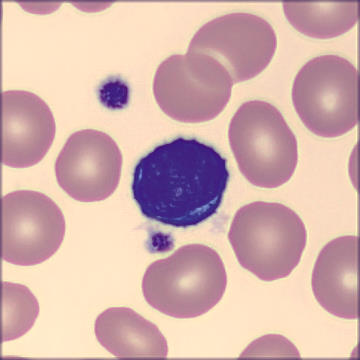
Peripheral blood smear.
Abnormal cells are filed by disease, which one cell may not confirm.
Chronic lymphocytic leukemia cell.